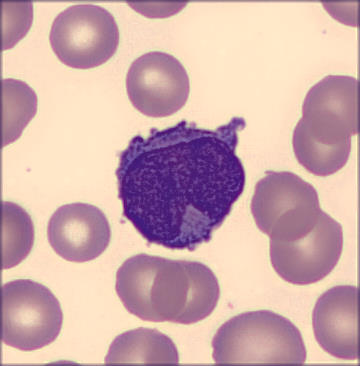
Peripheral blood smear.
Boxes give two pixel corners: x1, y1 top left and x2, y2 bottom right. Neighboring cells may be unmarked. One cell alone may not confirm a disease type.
Acute promyelocytic leukemia (AML-M3) cell: x1=114 y1=118 x2=247 y2=252